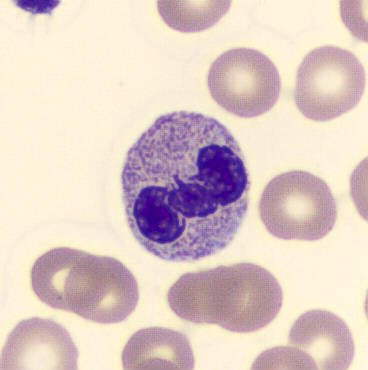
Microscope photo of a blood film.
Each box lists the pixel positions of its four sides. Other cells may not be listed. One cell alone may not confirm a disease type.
left=120, top=108, right=255, bottom=265: neutrophil